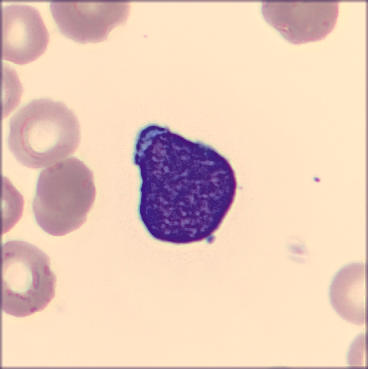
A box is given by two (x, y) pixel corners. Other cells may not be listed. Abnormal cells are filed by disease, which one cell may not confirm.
Stained blood film.
Lymphoblast: (132, 122)-(237, 245)